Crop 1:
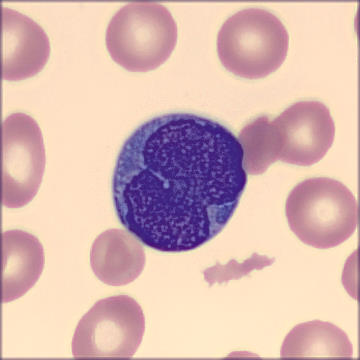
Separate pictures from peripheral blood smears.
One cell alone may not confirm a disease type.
Acute promyelocytic leukemia (AML-M3) cell.
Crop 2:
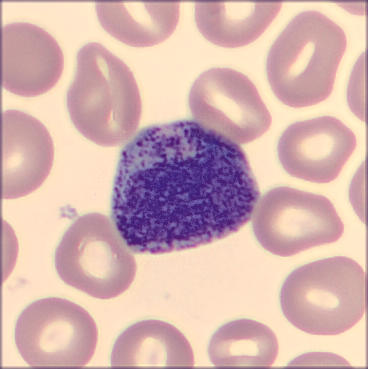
Myelocyte.
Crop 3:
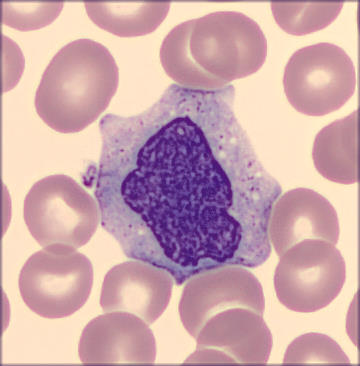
Monocyte.
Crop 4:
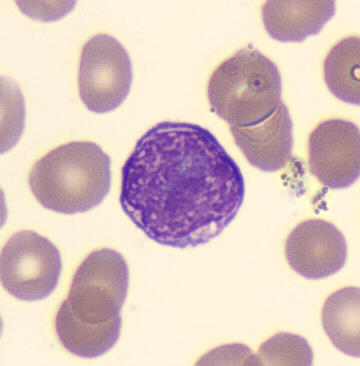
Mantle cell lymphoma cell.